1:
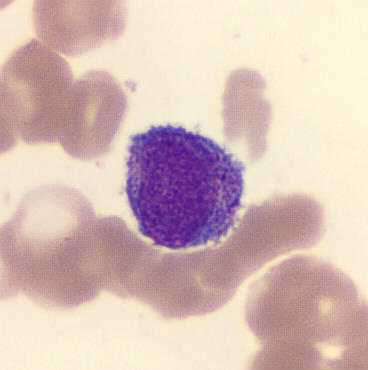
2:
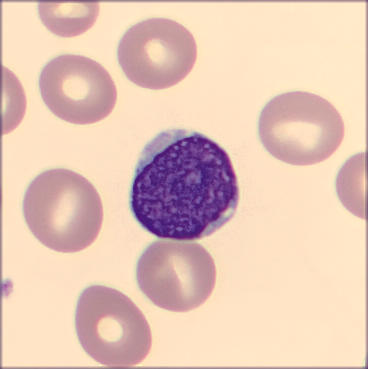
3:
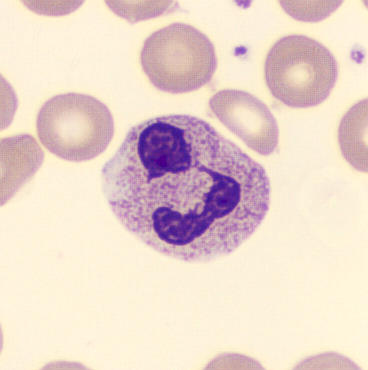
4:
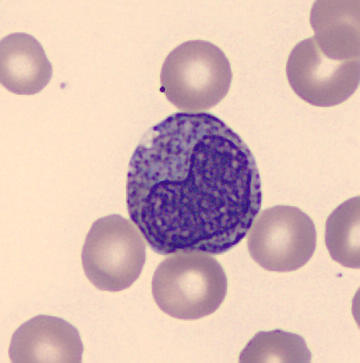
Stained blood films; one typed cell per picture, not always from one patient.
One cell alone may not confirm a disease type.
1: acute promyelocytic leukemia (AML-M3) cell
2: lymphocyte
3: neutrophil
4: metamyelocyte